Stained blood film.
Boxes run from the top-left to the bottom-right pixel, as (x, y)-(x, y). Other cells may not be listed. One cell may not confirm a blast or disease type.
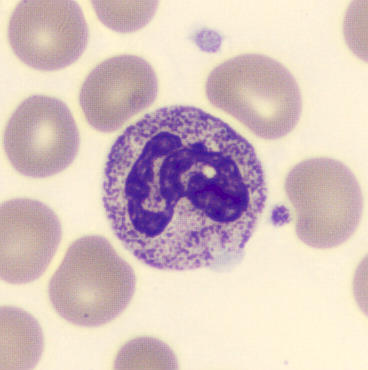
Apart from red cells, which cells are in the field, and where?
Neutrophil: (96, 102)-(268, 275)